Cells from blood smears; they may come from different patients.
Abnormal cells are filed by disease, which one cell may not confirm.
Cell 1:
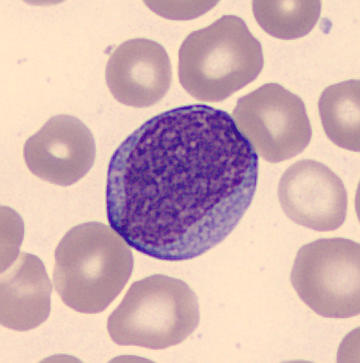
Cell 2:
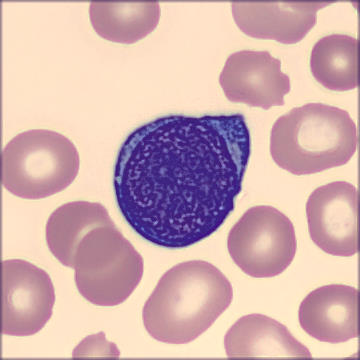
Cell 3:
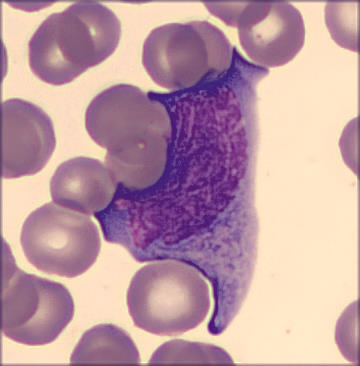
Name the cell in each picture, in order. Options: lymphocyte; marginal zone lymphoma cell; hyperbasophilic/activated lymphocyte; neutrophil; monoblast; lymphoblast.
Cell 1: monoblast
Cell 2: lymphoblast
Cell 3: hyperbasophilic/activated lymphocyte